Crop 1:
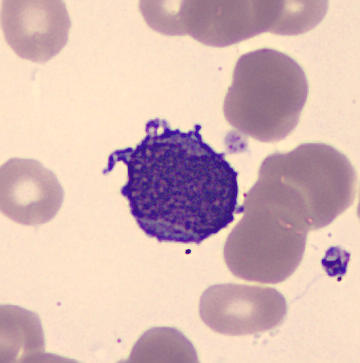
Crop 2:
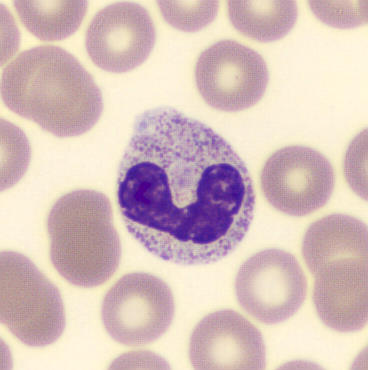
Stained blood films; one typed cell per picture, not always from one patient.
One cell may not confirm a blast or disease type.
Crop 1: acute promyelocytic leukemia (AML-M3) cell
Crop 2: neutrophil